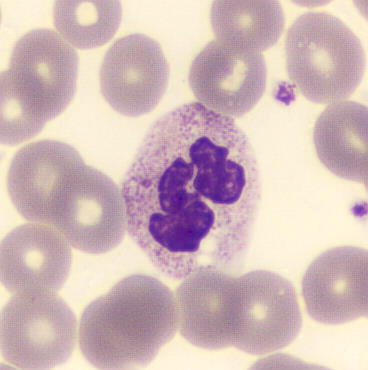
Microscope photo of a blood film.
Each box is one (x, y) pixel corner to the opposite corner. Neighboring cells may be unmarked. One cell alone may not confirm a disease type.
(120, 101) to (263, 280): neutrophil